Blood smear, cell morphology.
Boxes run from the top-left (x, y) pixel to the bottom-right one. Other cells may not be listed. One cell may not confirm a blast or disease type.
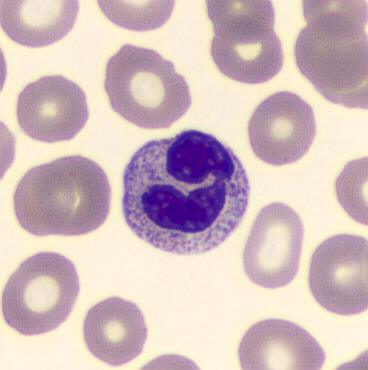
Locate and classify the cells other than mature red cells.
Neutrophil: (119, 125) to (253, 259)